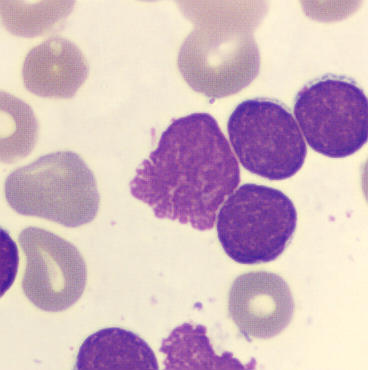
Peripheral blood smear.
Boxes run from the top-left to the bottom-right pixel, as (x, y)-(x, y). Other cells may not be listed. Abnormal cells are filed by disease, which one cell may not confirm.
4 cells are marked: chronic lymphocytic leukemia cell (3) and lysed cell (1).
Lysed cell: (129, 109)-(242, 230)
Chronic lymphocytic leukemia cell: (206, 99)-(305, 169)
Chronic lymphocytic leukemia cell: (223, 191)-(293, 263)
Chronic lymphocytic leukemia cell: (300, 63)-(363, 152)